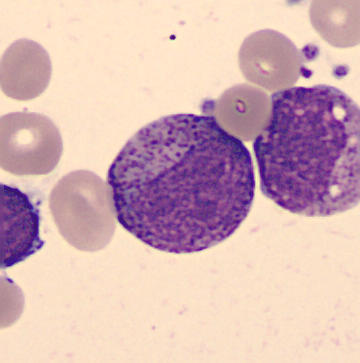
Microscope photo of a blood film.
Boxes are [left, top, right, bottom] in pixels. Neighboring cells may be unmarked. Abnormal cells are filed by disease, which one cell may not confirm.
Promyelocyte: [103, 112, 256, 257]
Promyelocyte: [243, 33, 360, 232]